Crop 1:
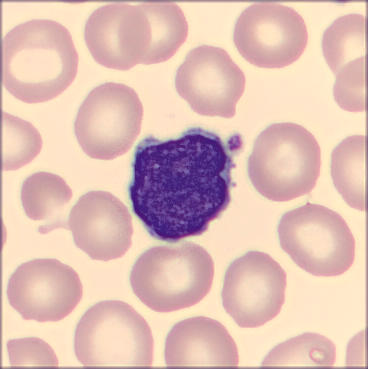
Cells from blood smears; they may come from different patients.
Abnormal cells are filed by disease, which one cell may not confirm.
Sézary cell.
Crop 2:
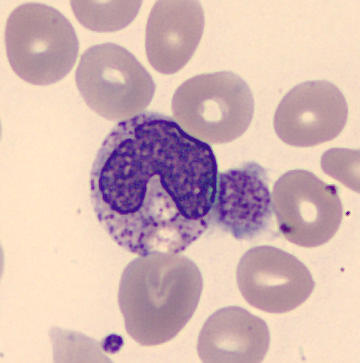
Metamyelocyte.
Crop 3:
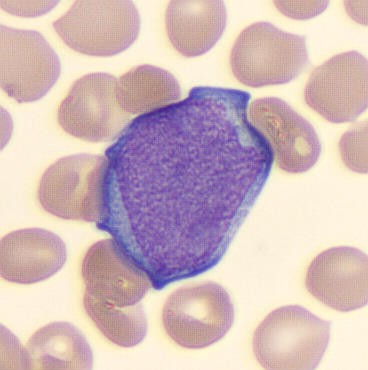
Myeloblast.
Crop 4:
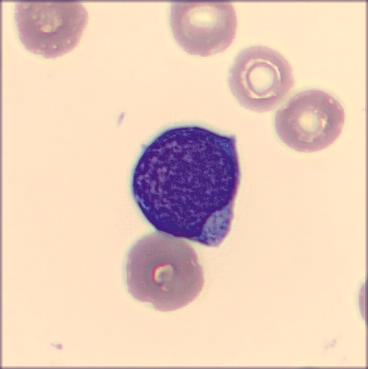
Lymphoblast.